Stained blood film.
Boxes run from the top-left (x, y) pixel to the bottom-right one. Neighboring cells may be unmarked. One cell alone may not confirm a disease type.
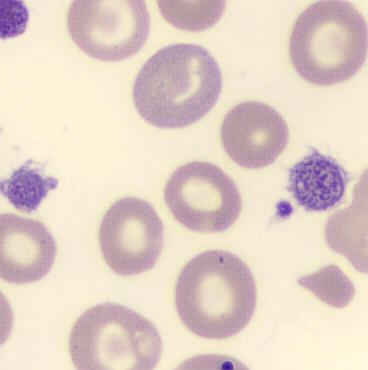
(282, 133) to (355, 217): giant platelet